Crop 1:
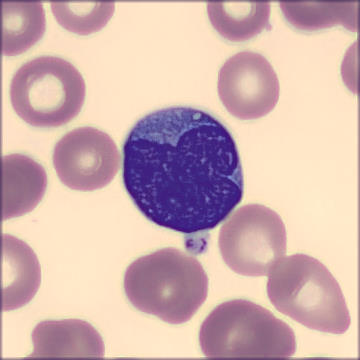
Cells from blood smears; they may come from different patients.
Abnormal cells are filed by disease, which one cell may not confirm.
Undifferentiated blast.
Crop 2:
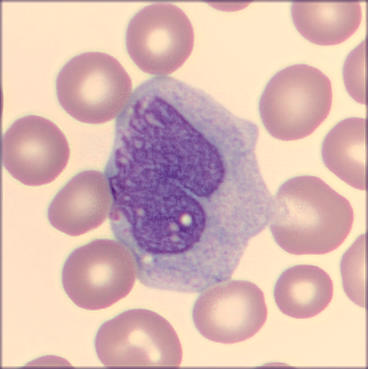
Monocyte.
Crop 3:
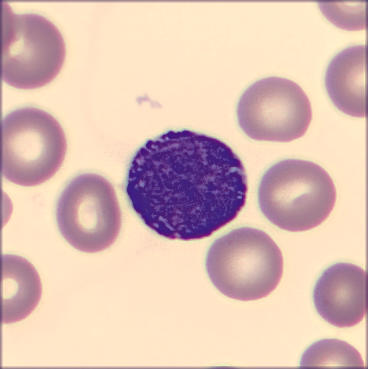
Basophil.
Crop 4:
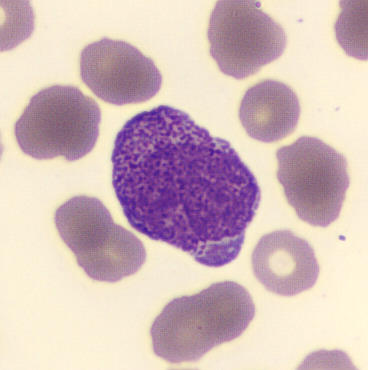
Acute promyelocytic leukemia (AML-M3) cell.